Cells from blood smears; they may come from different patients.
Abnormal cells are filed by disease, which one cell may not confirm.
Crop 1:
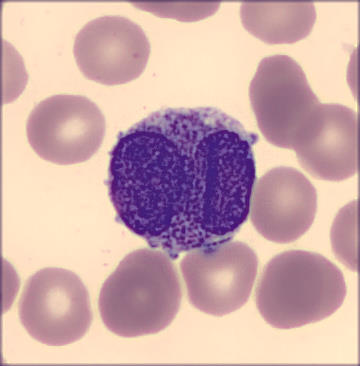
Acute promyelocytic leukemia (AML-M3) cell.
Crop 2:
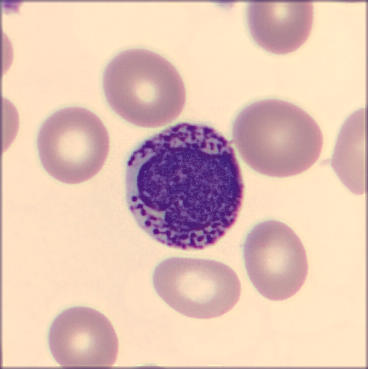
Basophil.
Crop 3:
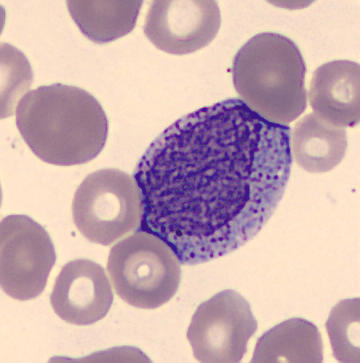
Myelocyte.
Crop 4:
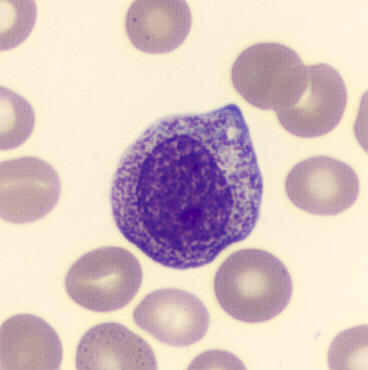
Promyelocyte.
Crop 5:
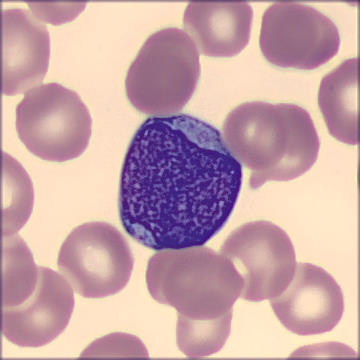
Myeloblast.
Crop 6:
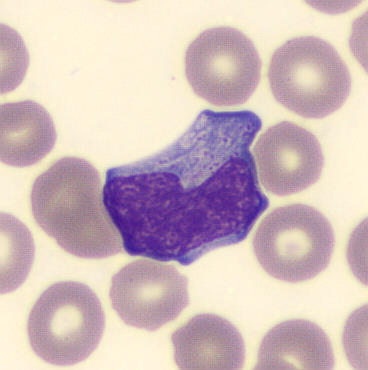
Hyperbasophilic/activated lymphocyte.